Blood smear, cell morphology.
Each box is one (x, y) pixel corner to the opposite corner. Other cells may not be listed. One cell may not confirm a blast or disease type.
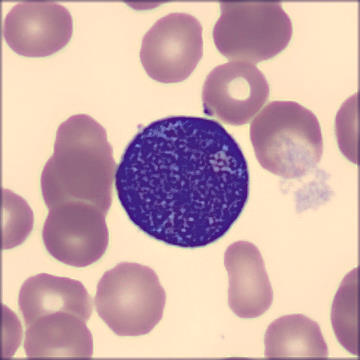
(114, 113) to (253, 251): acute promyelocytic leukemia (AML-M3) cell